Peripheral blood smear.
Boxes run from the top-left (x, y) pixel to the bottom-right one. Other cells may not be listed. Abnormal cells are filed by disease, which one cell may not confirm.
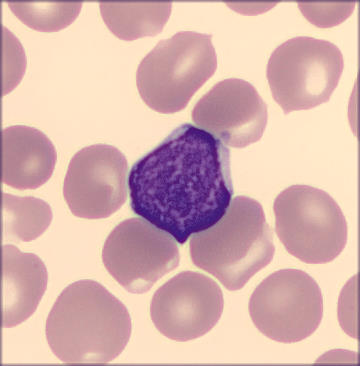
Chronic lymphocytic leukemia cell: (127, 122) to (233, 243)